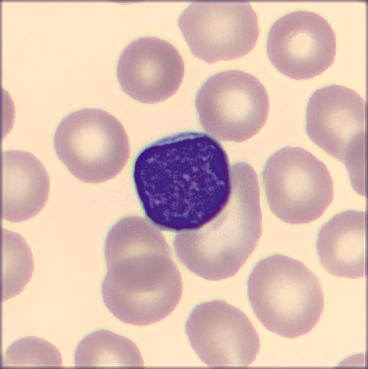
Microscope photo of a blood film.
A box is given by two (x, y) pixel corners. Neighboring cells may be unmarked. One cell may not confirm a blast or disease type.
Chronic lymphocytic leukemia cell: (131, 128)-(230, 230)